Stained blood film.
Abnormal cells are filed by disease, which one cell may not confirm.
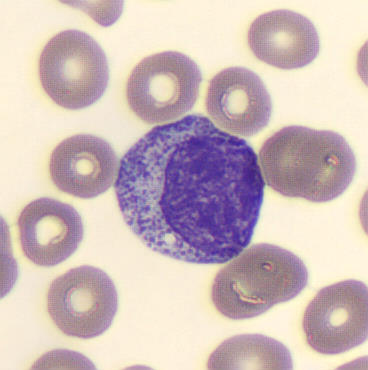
Classified as a myelocyte.